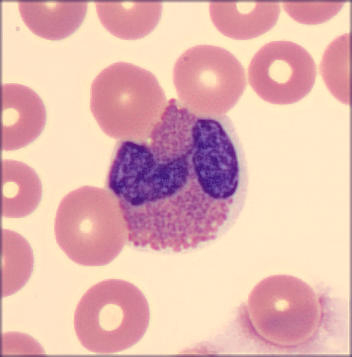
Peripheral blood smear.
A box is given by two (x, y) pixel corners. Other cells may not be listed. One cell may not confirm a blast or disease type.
Eosinophil: (106, 101)-(250, 254)